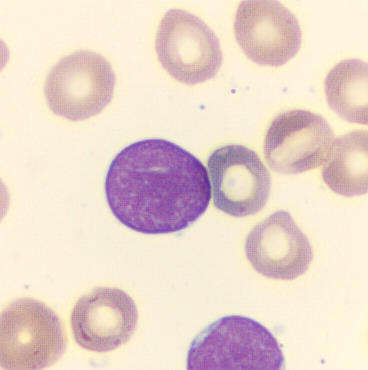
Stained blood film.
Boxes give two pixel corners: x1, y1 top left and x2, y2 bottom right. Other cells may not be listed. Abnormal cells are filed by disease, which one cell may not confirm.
x1=103 y1=135 x2=212 y2=239: lymphoblast